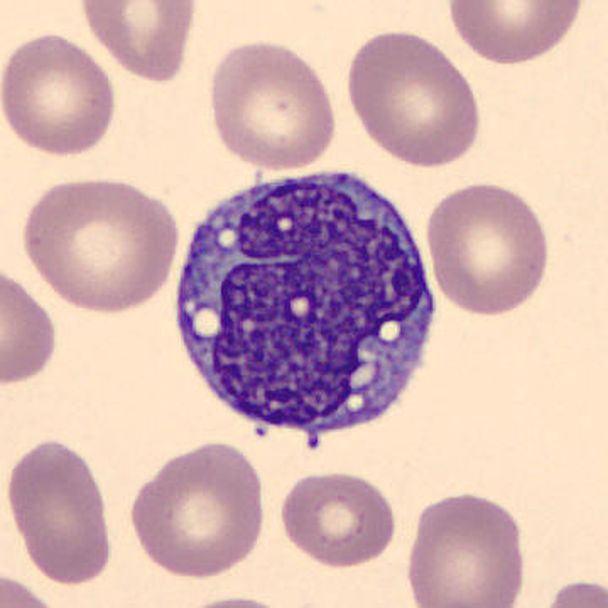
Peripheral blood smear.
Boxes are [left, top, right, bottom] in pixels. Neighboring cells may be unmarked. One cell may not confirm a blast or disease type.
[176, 168, 436, 436]: monoblast